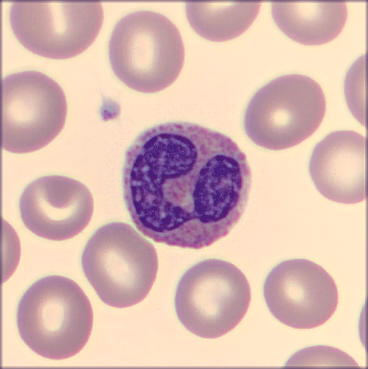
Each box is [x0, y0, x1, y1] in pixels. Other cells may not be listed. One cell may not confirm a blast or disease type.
Microscope photo of a blood film.
[121, 119, 252, 250]: eosinophil